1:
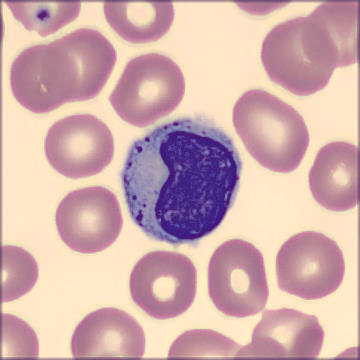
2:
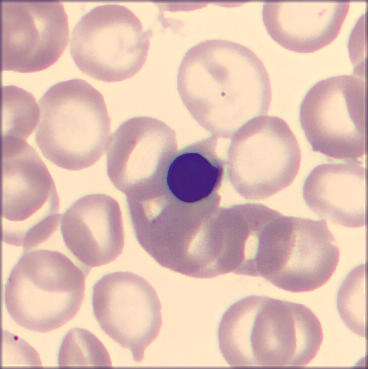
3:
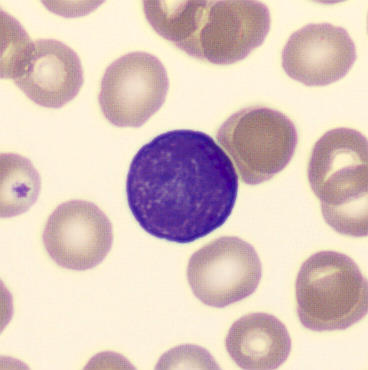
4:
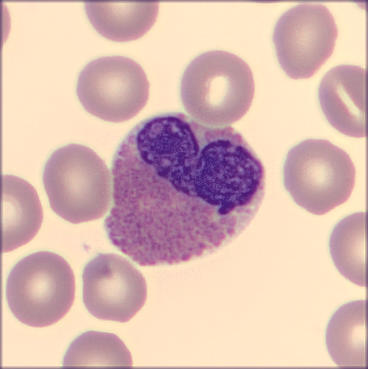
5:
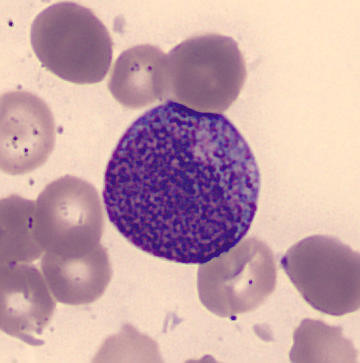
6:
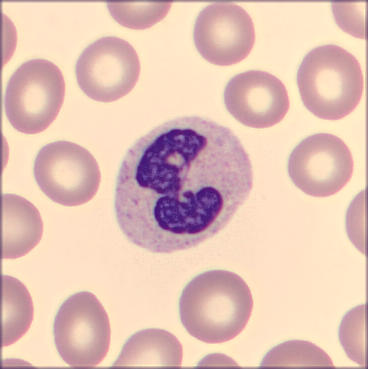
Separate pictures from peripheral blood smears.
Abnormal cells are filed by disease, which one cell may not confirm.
1: large granular lymphocyte
2: erythroblast
3: mantle cell lymphoma cell
4: eosinophil
5: promyelocyte
6: neutrophil